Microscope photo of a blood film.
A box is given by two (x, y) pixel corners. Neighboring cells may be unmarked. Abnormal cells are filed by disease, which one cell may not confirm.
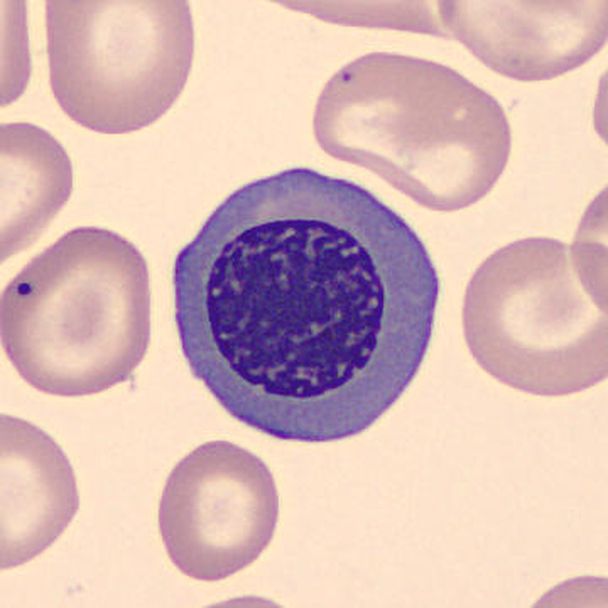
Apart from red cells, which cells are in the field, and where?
Erythroblast: (170, 166)-(442, 446)